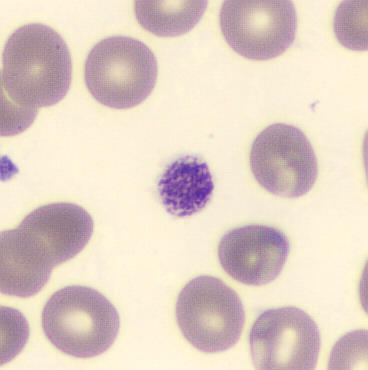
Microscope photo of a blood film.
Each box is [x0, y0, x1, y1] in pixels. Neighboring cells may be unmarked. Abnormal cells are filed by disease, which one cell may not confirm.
Giant platelet: [146, 145, 228, 217]